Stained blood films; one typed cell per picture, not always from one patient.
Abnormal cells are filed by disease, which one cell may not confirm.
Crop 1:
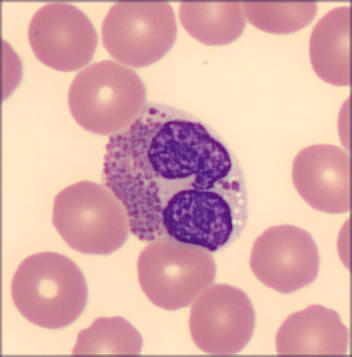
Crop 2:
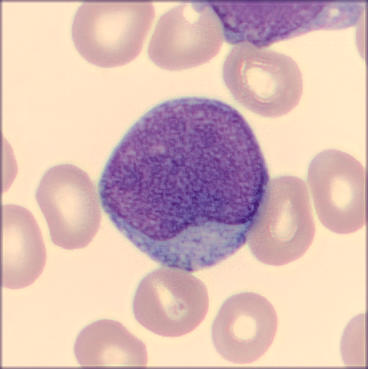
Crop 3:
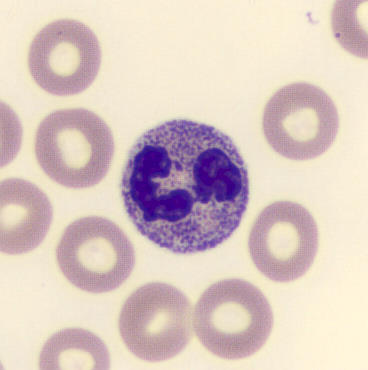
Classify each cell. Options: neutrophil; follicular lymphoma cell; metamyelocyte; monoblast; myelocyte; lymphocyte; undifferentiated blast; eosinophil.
Crop 1: eosinophil
Crop 2: monoblast
Crop 3: neutrophil